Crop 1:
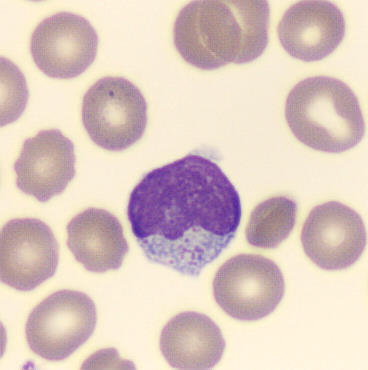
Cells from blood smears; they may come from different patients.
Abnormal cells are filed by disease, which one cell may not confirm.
Large granular lymphocyte.
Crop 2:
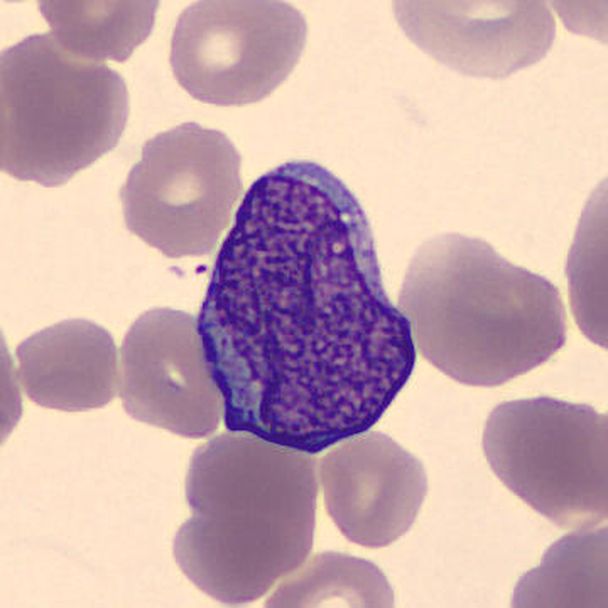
Myeloblast.
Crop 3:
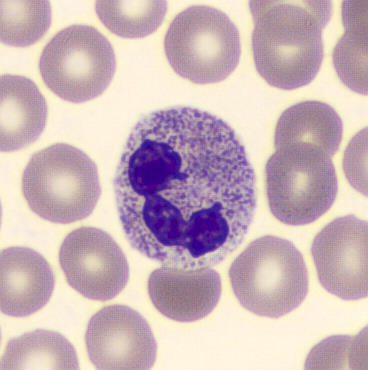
Neutrophil.